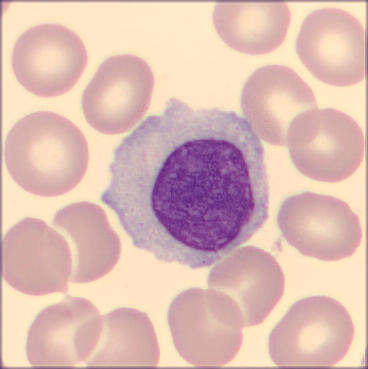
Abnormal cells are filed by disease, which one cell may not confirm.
Blood smear, cell morphology.
This is a hyperbasophilic/activated lymphocyte.